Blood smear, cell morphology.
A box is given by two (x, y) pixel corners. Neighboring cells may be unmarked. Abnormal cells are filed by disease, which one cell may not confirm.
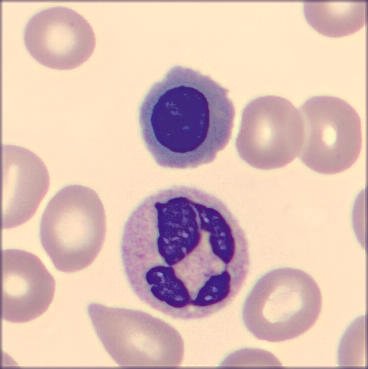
(118, 181)-(250, 321): neutrophil
(137, 64)-(234, 169): erythroblast